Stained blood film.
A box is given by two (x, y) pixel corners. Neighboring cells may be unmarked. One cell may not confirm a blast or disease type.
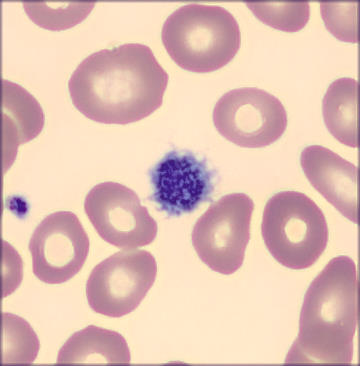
(146, 150)-(216, 216): giant platelet